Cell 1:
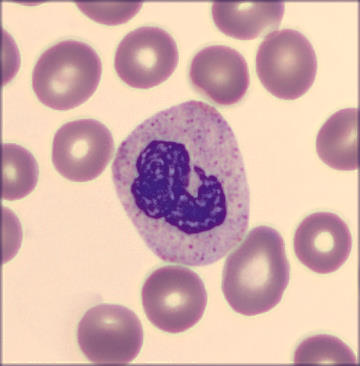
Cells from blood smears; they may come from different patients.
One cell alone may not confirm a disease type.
Neutrophil.
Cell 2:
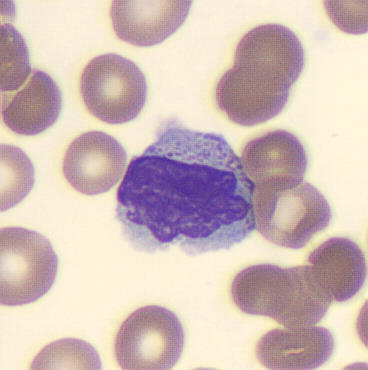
Large granular lymphocyte.